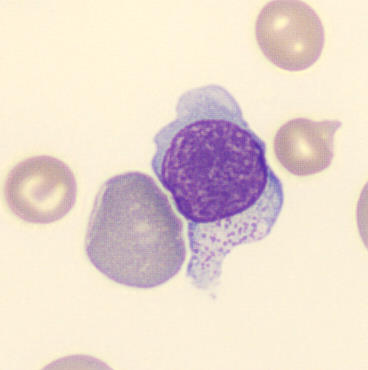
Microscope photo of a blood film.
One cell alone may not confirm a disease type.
This is a hyperbasophilic/activated lymphocyte.